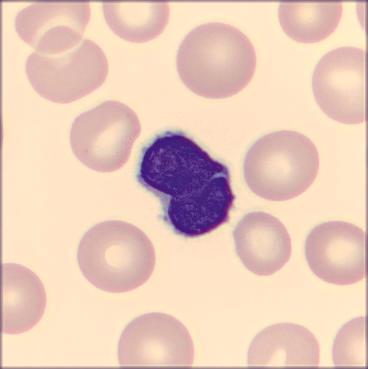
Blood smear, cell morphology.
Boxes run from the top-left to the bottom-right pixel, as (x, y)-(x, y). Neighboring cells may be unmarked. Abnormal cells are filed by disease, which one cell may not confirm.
(135, 127)-(233, 238): Sézary cell